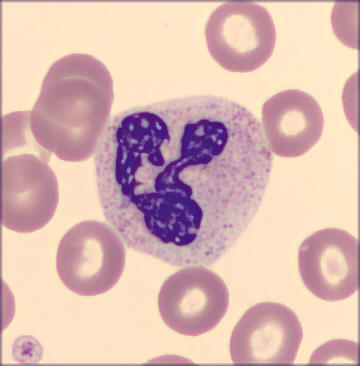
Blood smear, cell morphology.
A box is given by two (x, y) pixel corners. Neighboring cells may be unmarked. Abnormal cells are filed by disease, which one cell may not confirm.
Neutrophil: (93, 91)-(273, 270)